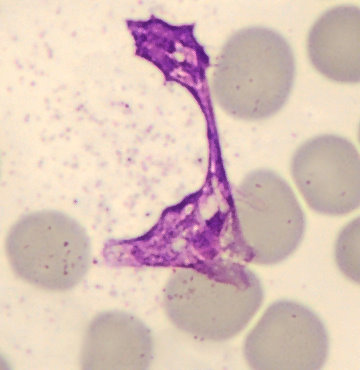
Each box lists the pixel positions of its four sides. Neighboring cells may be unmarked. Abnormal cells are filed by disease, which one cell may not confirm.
Blood smear, cell morphology.
left=99, top=9, right=258, bottom=281: lysed cell